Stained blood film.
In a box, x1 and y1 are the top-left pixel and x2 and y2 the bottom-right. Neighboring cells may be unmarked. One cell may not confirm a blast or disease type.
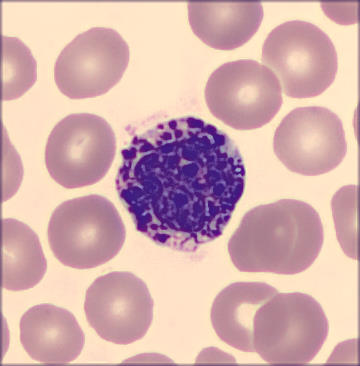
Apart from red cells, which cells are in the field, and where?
Basophil: x1=115 y1=111 x2=247 y2=259